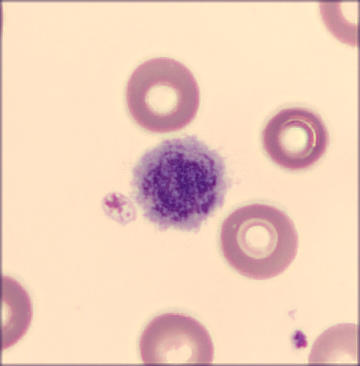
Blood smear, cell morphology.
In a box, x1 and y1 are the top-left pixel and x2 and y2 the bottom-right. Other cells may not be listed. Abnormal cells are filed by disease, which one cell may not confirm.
x1=131 y1=135 x2=227 y2=232: giant platelet